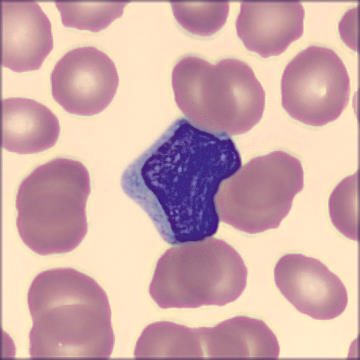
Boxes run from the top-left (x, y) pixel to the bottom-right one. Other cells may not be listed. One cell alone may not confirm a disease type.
Stained blood film.
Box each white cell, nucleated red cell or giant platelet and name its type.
Chronic lymphocytic leukemia cell: (120, 117) to (243, 244)